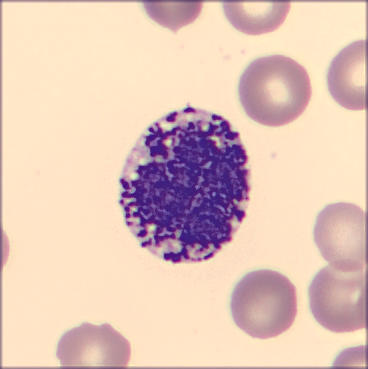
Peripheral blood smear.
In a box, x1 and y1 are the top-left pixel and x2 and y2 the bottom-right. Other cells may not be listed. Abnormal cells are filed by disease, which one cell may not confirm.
x1=115 y1=106 x2=253 y2=265: basophil